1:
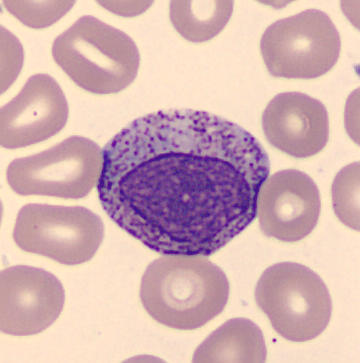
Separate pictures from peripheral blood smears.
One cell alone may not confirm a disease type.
Promyelocyte.
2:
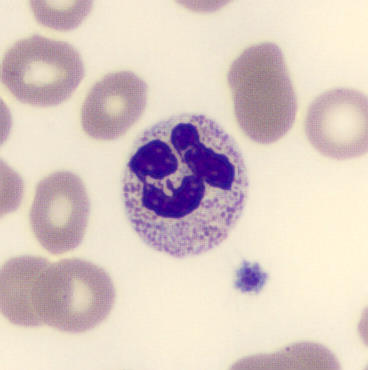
Neutrophil.
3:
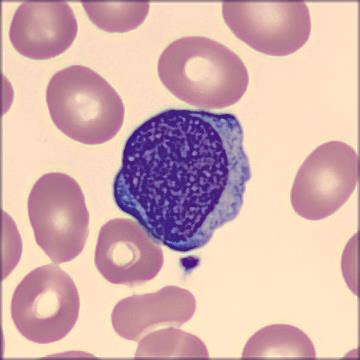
Undifferentiated blast.